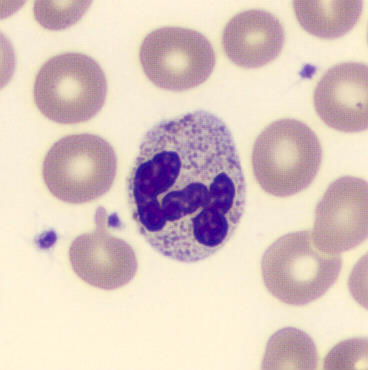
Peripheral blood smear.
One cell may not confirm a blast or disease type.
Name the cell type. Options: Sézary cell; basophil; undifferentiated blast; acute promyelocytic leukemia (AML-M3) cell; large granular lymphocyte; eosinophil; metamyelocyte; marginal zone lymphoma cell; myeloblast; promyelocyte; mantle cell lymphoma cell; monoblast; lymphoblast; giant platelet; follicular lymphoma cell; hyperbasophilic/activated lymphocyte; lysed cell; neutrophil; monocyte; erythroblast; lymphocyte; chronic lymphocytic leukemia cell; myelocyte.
The cell is a neutrophil.